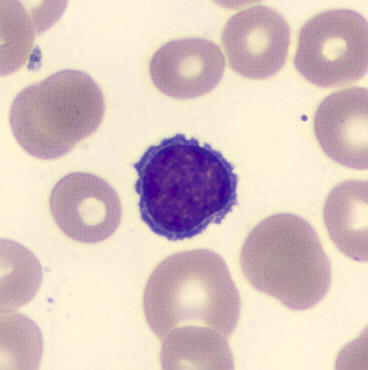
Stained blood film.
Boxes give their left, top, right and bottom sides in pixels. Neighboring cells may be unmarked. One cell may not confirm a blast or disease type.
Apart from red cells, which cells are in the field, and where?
Lymphocyte: left=132, top=130, right=241, bottom=242